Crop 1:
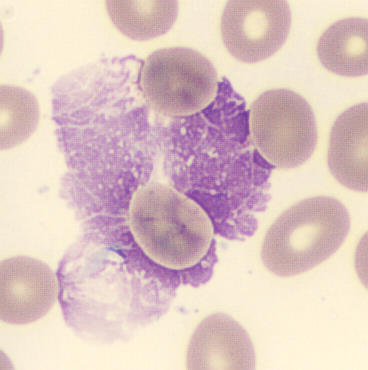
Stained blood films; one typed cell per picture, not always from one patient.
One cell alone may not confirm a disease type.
Lysed cell.
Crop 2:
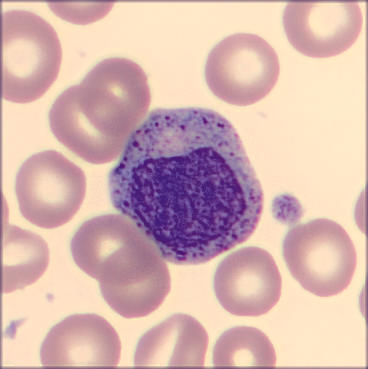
Myelocyte.
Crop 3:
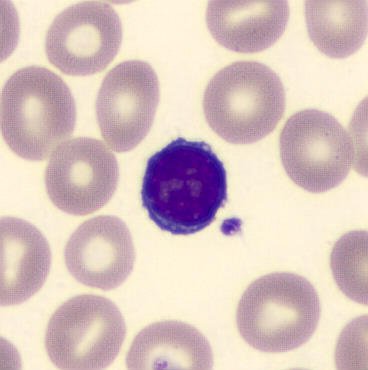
Lymphocyte.